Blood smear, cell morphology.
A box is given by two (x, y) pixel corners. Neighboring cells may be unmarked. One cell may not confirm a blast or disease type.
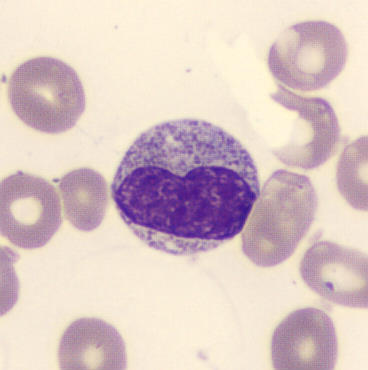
(108, 116)-(261, 261): metamyelocyte